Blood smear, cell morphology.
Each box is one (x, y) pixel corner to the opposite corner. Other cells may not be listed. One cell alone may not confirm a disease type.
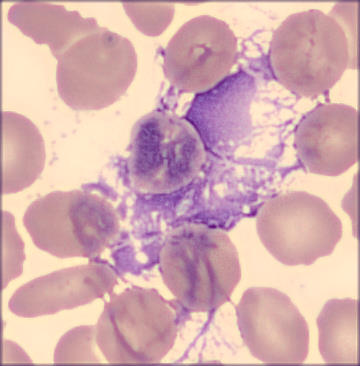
(90, 44) to (303, 271): lysed cell